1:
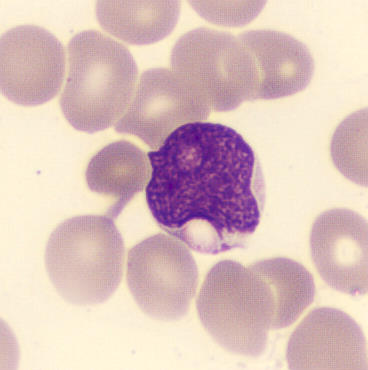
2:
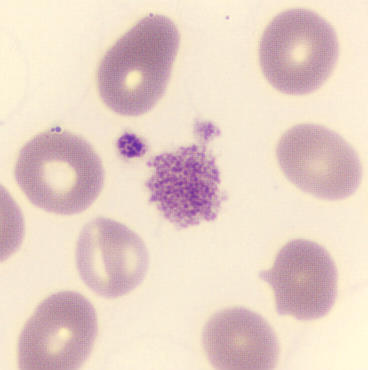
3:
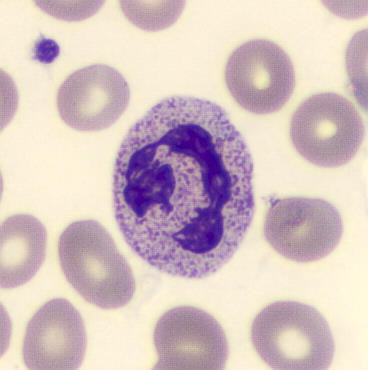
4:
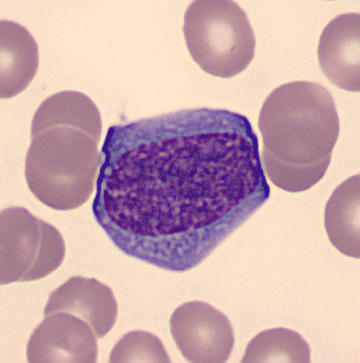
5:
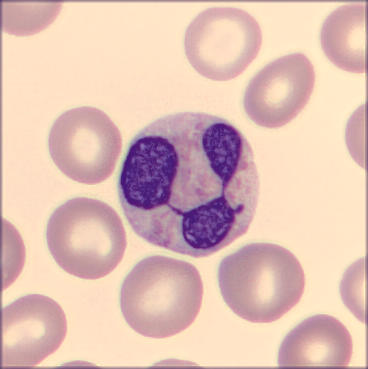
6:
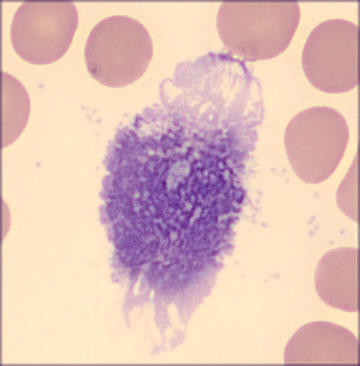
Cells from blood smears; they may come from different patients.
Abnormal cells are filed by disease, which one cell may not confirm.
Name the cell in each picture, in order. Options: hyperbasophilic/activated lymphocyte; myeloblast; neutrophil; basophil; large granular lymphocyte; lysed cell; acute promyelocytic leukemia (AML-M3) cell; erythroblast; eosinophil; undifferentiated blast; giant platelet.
1: myeloblast
2: giant platelet
3: neutrophil
4: hyperbasophilic/activated lymphocyte
5: eosinophil
6: lysed cell